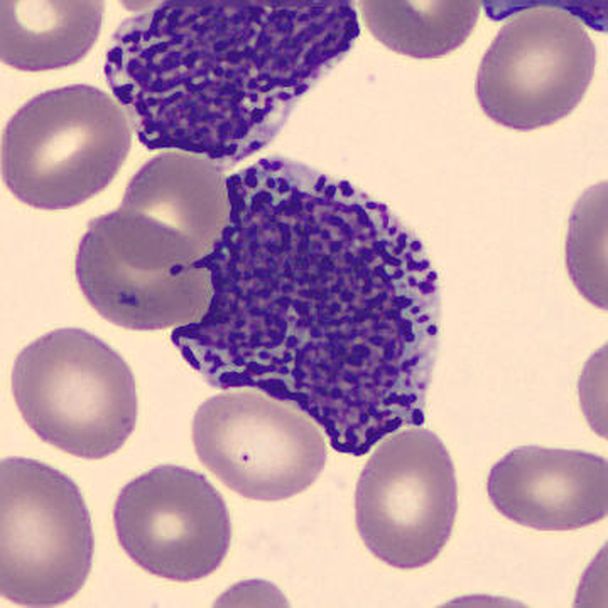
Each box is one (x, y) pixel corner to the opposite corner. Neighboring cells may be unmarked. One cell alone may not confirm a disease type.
Peripheral blood smear.
(165, 157) to (448, 458): basophil